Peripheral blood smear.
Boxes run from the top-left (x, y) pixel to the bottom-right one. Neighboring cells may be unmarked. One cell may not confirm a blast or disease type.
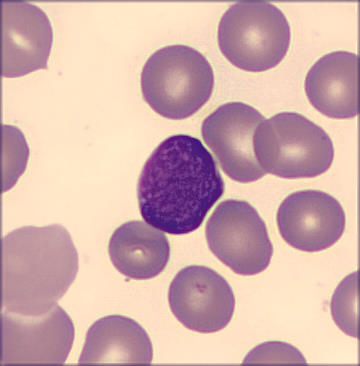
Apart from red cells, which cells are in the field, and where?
Follicular lymphoma cell: (134, 132) to (222, 236)